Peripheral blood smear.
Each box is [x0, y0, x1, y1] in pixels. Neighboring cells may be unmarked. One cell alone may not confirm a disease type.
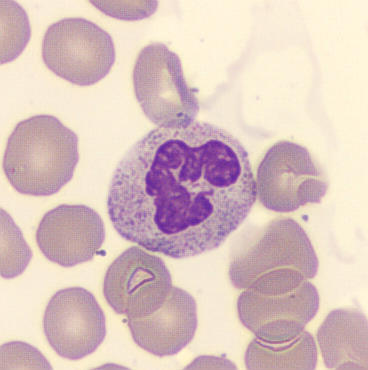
[102, 116, 259, 262]: neutrophil